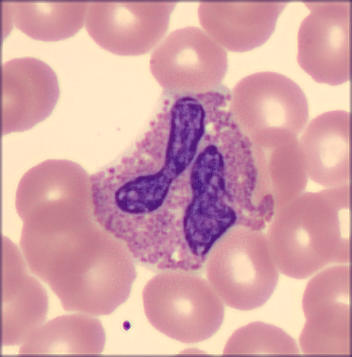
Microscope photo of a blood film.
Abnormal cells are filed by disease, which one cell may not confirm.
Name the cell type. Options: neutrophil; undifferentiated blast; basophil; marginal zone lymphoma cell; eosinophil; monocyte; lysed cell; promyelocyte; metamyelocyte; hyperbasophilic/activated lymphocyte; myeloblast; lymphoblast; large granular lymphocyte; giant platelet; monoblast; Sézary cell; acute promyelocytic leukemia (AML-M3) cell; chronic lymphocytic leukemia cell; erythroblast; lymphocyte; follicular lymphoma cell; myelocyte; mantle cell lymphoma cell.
This is an eosinophil.